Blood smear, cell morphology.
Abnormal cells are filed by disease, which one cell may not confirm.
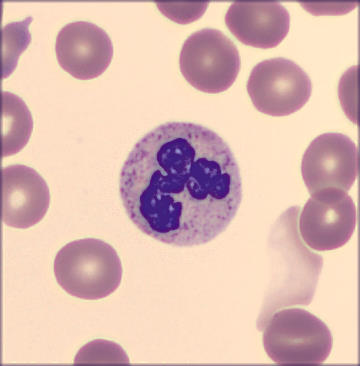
Neutrophil.